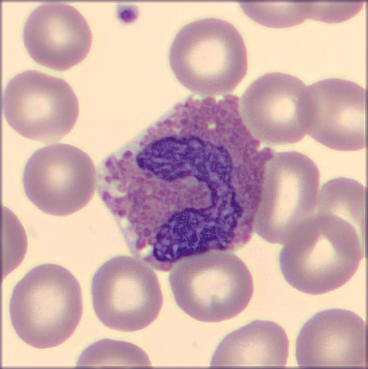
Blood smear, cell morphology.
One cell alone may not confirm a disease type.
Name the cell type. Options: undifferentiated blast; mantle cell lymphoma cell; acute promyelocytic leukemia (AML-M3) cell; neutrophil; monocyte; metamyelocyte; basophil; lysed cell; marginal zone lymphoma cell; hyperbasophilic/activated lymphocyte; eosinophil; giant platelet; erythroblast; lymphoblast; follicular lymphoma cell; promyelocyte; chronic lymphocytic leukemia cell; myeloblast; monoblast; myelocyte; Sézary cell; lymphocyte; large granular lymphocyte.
This is an eosinophil.